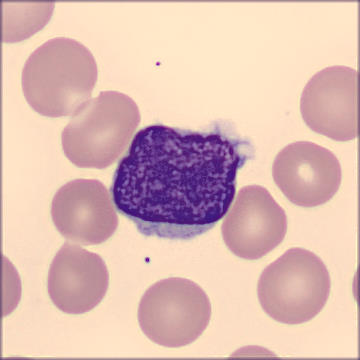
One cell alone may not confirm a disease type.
Peripheral blood smear.
This is a mantle cell lymphoma cell.